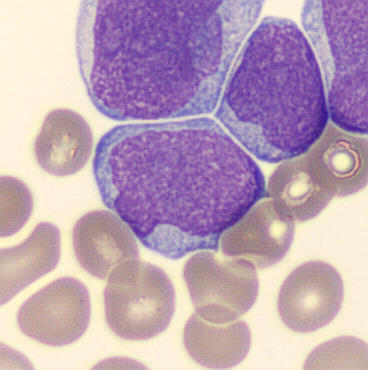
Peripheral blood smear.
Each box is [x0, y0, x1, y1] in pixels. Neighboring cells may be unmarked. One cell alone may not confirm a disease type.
[66, 0, 226, 118]: monoblast
[89, 111, 265, 260]: monoblast